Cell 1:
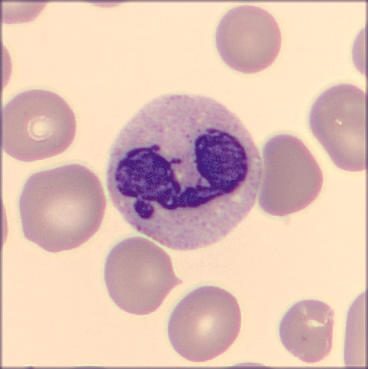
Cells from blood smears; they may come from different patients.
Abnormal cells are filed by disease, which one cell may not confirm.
Neutrophil.
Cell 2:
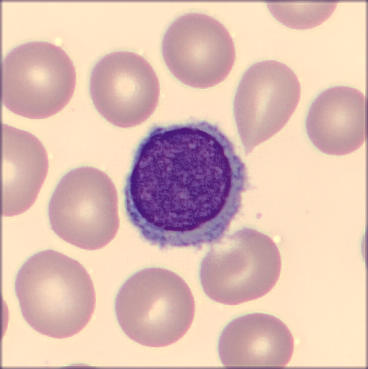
Marginal zone lymphoma cell.
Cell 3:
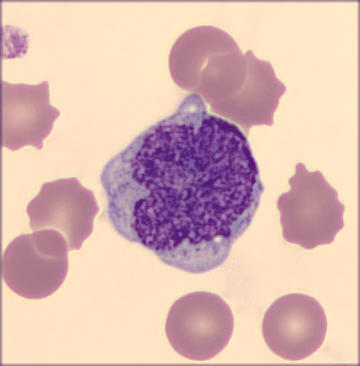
Monocyte.
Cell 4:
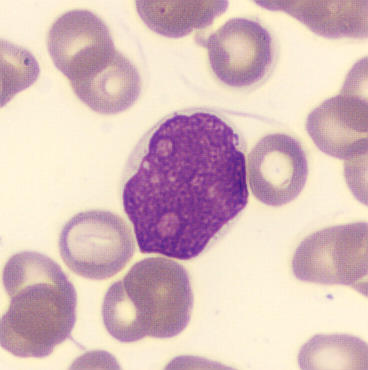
Lymphoblast.
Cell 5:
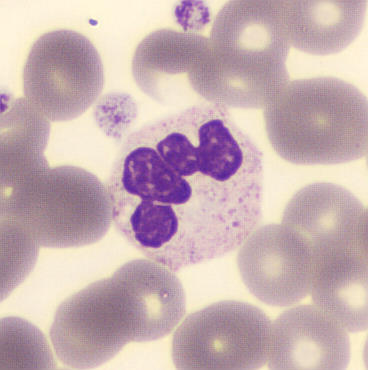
Neutrophil.
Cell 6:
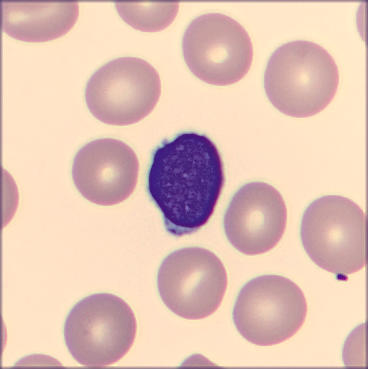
Lymphocyte.